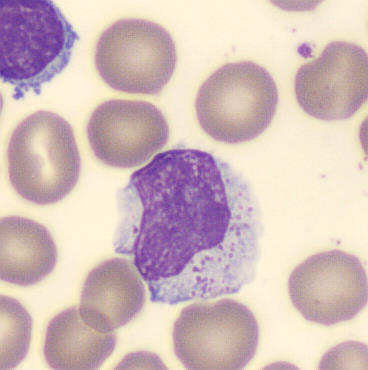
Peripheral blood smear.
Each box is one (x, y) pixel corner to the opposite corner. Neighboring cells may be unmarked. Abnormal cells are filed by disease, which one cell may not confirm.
(0, 0) to (78, 98): large granular lymphocyte
(111, 144) to (261, 308): large granular lymphocyte